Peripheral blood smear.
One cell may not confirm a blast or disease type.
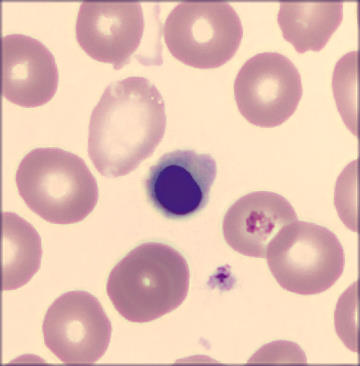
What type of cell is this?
Erythroblast.